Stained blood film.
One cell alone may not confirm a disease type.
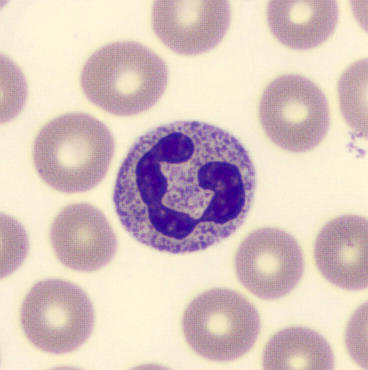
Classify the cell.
Neutrophil.